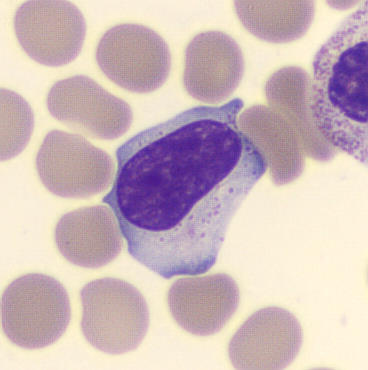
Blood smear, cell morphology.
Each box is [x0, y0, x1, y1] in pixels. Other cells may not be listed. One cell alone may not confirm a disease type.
Large granular lymphocyte: [105, 102, 267, 280]